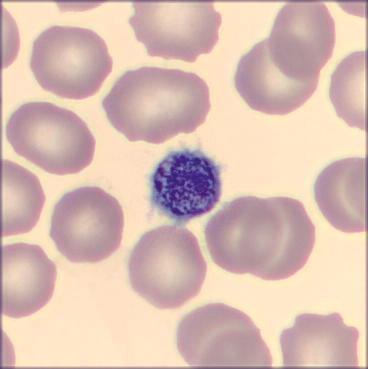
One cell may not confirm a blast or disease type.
Peripheral blood smear.
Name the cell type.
The cell is a giant platelet.